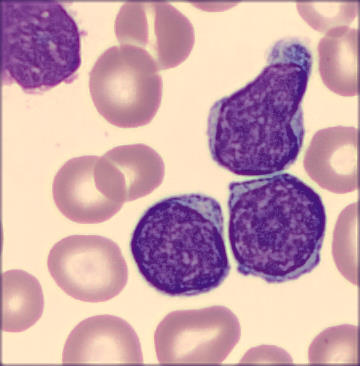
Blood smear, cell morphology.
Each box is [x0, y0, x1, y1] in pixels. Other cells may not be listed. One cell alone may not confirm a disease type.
4 cells are marked: chronic lymphocytic leukemia cell (4).
Chronic lymphocytic leukemia cell: [0, 0, 119, 106]
Chronic lymphocytic leukemia cell: [128, 191, 230, 297]
Chronic lymphocytic leukemia cell: [203, 39, 312, 178]
Chronic lymphocytic leukemia cell: [226, 171, 325, 284]